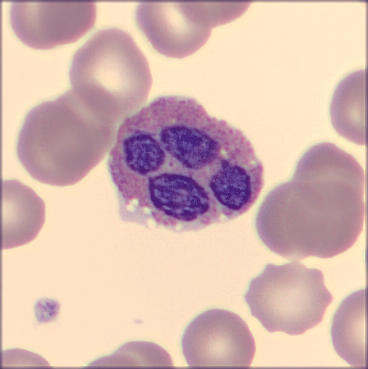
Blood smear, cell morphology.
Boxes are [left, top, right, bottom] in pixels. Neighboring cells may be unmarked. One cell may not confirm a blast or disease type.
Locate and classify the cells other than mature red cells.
Eosinophil: [106, 94, 262, 234]